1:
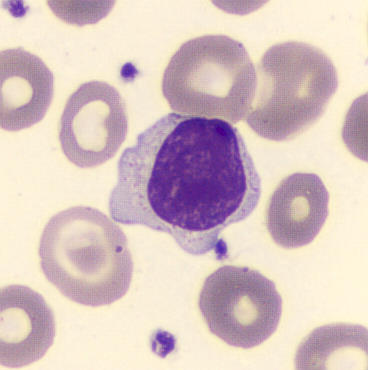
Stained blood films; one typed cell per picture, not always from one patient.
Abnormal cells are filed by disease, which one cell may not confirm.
Lymphocyte.
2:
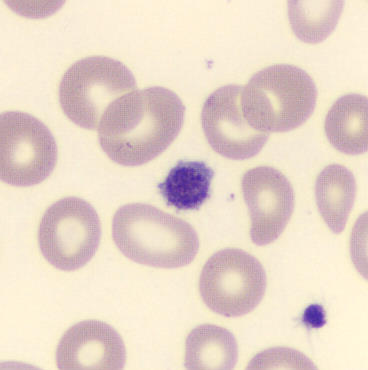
Giant platelet.
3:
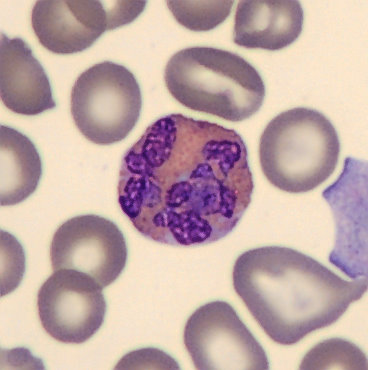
Eosinophil.